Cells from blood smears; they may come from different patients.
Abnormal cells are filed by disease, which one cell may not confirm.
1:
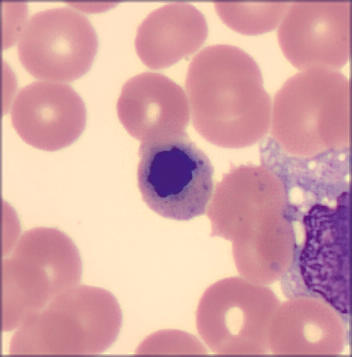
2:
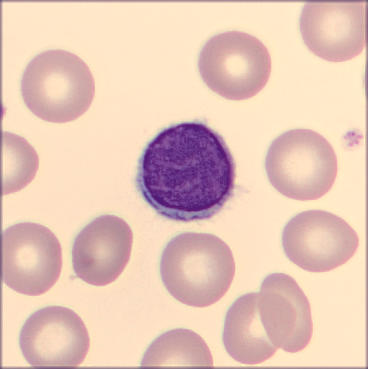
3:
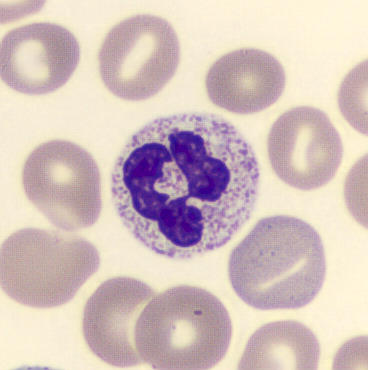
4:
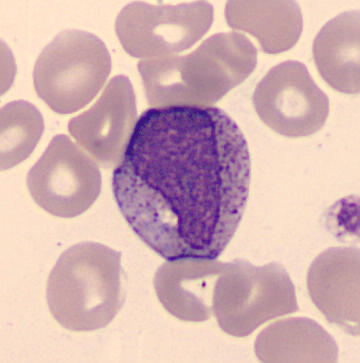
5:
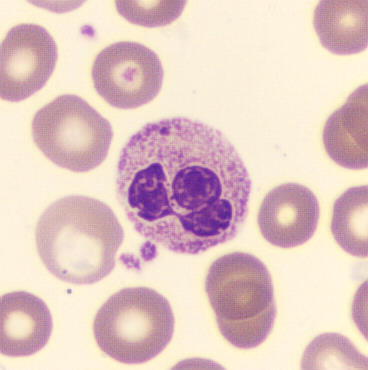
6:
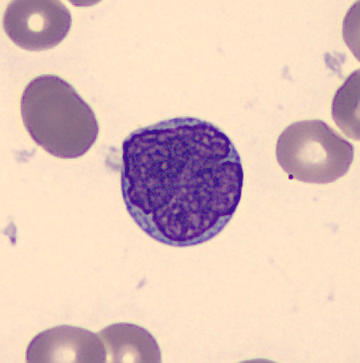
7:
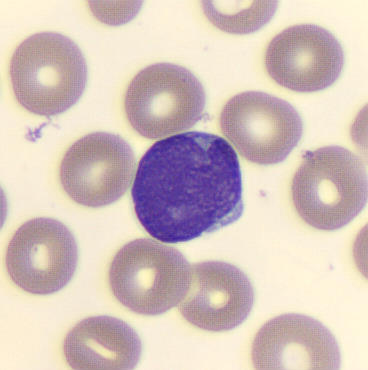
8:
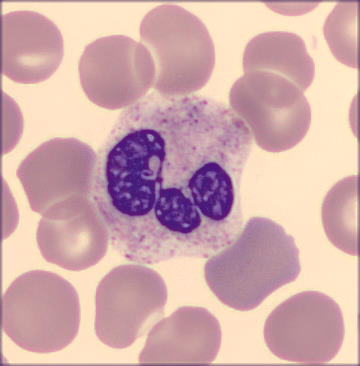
1: erythroblast
2: marginal zone lymphoma cell
3: neutrophil
4: myelocyte
5: neutrophil
6: lymphoblast
7: undifferentiated blast
8: neutrophil